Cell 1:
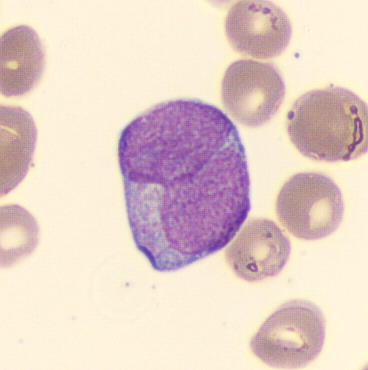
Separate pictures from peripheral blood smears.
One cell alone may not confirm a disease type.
Acute promyelocytic leukemia (AML-M3) cell.
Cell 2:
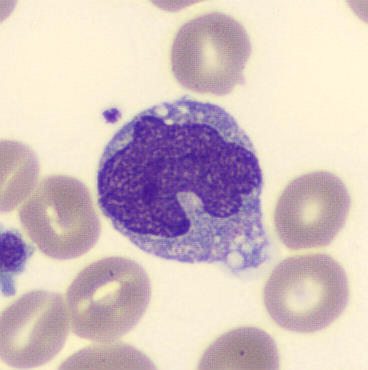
Monocyte.